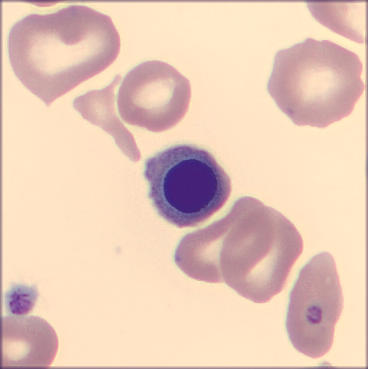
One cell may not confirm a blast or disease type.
Blood smear, cell morphology.
Erythroblast.